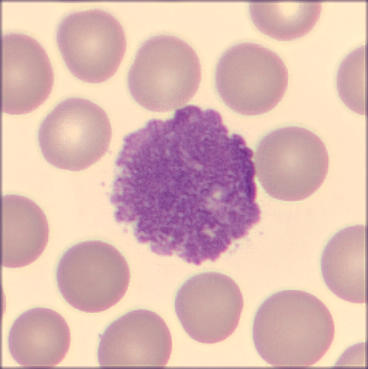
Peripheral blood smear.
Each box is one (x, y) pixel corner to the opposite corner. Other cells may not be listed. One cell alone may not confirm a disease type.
Lysed cell: (109, 105) to (260, 266)